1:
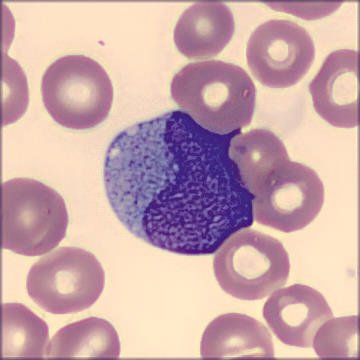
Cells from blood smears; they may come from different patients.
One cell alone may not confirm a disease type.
Myeloblast.
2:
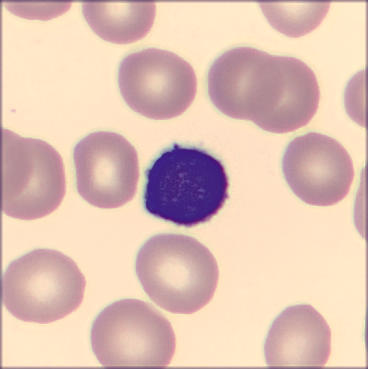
Lymphocyte.